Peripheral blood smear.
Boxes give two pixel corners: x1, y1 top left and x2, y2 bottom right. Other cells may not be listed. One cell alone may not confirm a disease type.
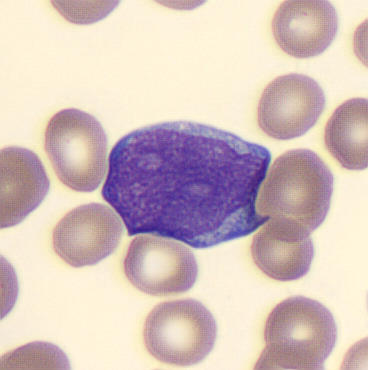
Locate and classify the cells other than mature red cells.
Myeloblast: x1=101 y1=114 x2=273 y2=251